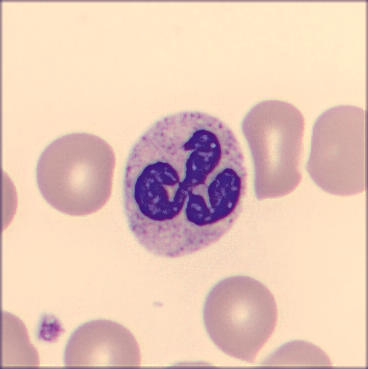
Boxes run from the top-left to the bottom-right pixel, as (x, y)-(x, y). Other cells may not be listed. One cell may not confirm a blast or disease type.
Stained blood film.
Neutrophil: (120, 107)-(248, 256)